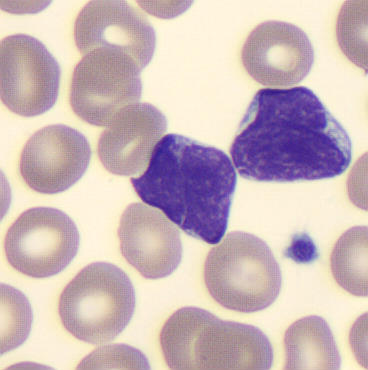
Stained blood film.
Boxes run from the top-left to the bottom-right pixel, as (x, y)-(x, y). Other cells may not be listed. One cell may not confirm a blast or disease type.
Follicular lymphoma cell: (121, 129)-(227, 241)
Follicular lymphoma cell: (236, 67)-(360, 167)